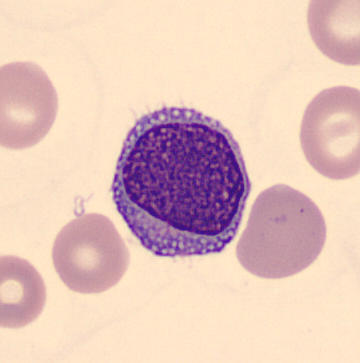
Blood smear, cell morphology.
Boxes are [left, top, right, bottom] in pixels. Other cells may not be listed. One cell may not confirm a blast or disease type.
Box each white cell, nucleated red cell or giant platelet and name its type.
Marginal zone lymphoma cell: [110, 102, 251, 258]